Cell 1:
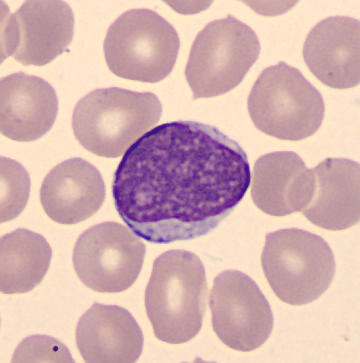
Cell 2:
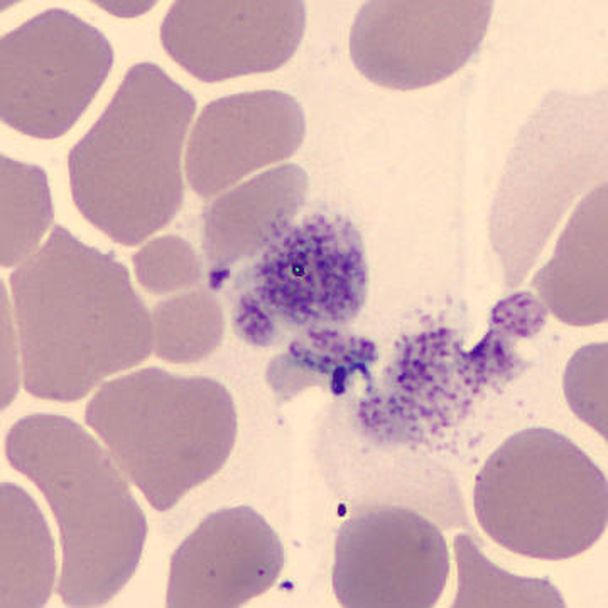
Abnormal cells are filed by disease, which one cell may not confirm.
Stained blood films; one typed cell per picture, not always from one patient.
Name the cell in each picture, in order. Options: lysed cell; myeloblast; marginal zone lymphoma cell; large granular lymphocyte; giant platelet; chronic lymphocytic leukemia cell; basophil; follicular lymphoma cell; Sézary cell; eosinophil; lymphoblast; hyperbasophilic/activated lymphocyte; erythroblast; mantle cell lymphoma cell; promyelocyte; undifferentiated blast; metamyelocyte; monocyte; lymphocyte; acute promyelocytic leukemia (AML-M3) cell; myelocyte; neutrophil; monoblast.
Cell 1: mantle cell lymphoma cell
Cell 2: giant platelet